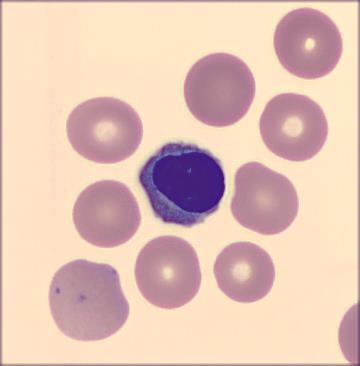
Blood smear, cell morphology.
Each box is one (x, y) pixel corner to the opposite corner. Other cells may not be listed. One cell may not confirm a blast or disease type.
(137, 138) to (227, 226): erythroblast